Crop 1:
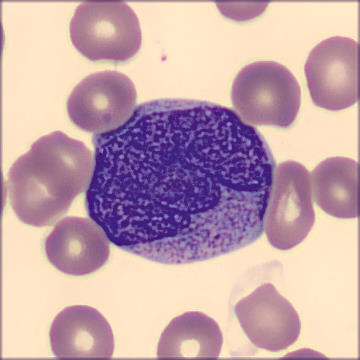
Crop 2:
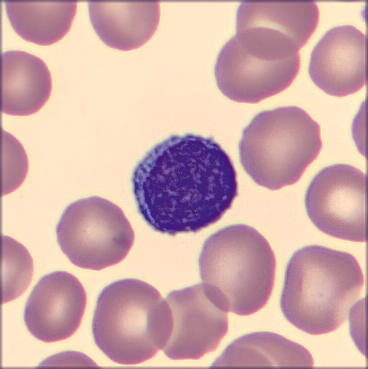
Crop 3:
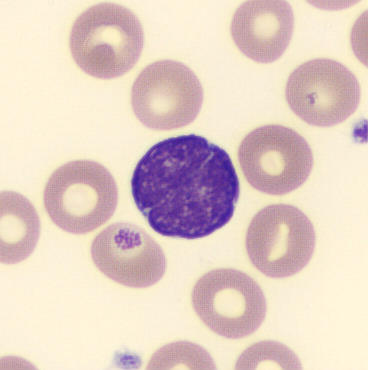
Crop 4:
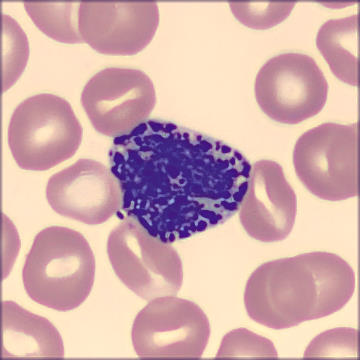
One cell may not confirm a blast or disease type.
Separate pictures from peripheral blood smears.
Crop 1: acute promyelocytic leukemia (AML-M3) cell
Crop 2: lymphocyte
Crop 3: mantle cell lymphoma cell
Crop 4: basophil